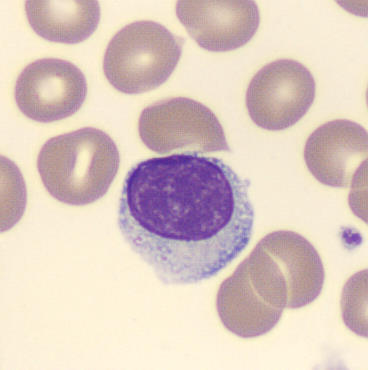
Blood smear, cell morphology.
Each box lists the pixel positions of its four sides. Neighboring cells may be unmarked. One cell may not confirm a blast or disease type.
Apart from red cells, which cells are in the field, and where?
Large granular lymphocyte: left=116, top=154, right=257, bottom=287